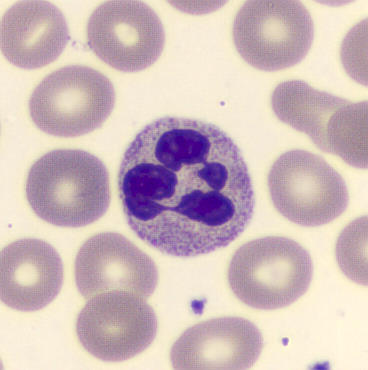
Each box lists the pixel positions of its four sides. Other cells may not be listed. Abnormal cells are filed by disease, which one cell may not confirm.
Peripheral blood smear.
Neutrophil: left=115, top=113, right=259, bottom=261